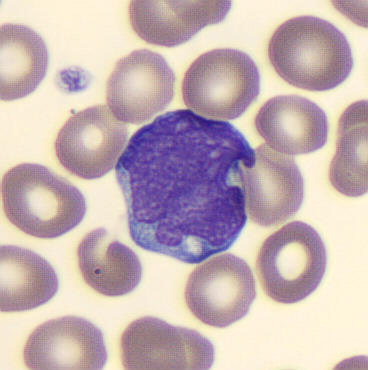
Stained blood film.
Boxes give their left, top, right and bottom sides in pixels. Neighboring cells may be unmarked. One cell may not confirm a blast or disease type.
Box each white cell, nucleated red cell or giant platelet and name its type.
Myeloblast: left=112, top=108, right=259, bottom=266